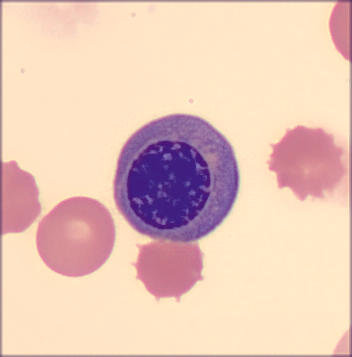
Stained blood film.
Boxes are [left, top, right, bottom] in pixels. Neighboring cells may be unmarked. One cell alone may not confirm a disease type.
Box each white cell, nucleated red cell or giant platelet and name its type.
Erythroblast: [112, 112, 242, 243]